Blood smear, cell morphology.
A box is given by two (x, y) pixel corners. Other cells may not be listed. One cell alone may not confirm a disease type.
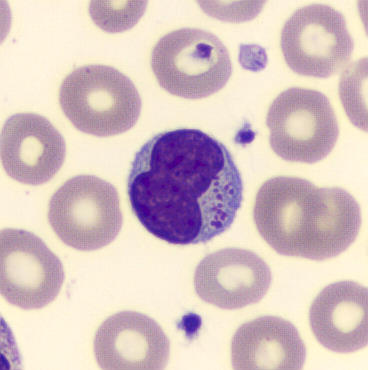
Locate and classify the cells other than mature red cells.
Large granular lymphocyte: (125, 125)-(245, 248)